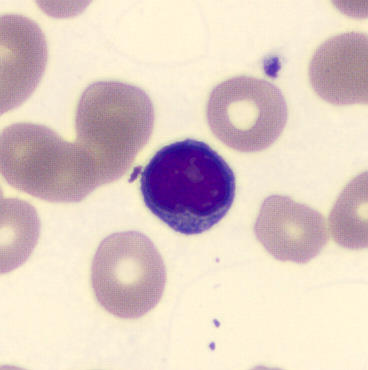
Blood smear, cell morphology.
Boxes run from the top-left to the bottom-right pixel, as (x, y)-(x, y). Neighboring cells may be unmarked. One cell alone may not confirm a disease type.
Lymphocyte: (140, 135)-(237, 237)